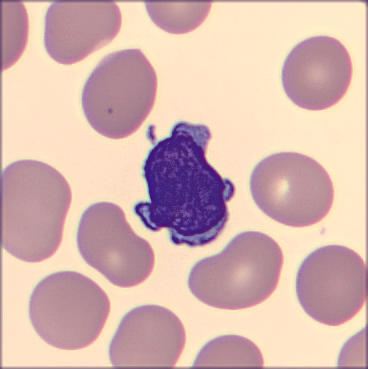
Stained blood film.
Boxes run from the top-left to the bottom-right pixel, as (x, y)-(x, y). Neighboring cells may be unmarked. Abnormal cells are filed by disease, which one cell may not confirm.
Lymphocyte: (134, 121)-(231, 249)